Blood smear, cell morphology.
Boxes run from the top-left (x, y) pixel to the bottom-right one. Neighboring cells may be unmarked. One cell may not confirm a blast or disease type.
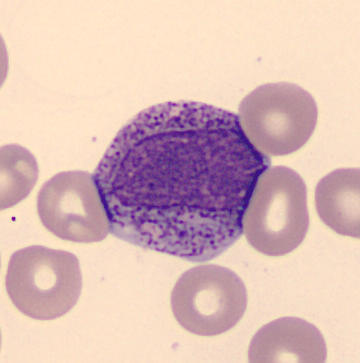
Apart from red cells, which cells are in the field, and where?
Promyelocyte: (92, 96) to (266, 262)